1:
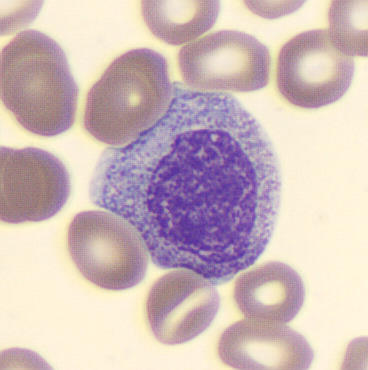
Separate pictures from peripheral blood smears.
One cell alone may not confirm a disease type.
Myelocyte.
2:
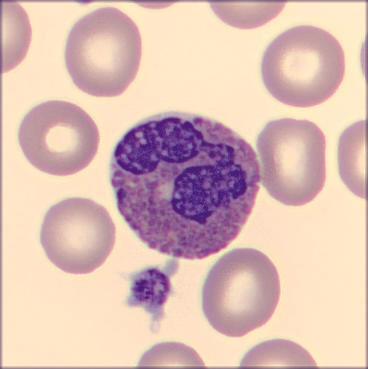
Eosinophil.
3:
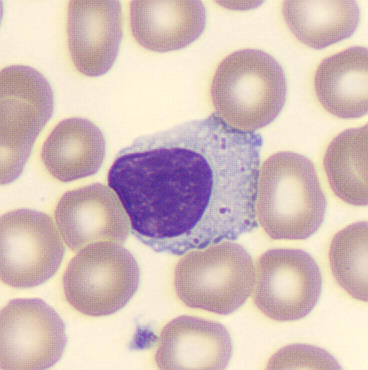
Large granular lymphocyte.
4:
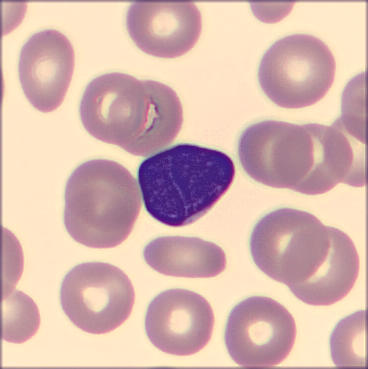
Follicular lymphoma cell.